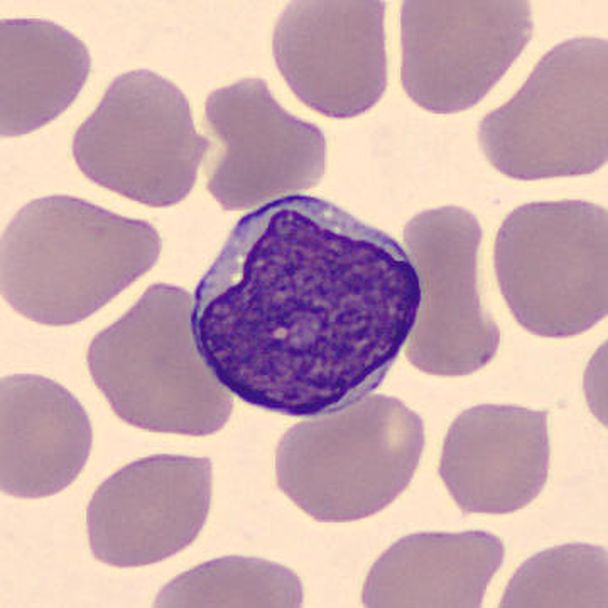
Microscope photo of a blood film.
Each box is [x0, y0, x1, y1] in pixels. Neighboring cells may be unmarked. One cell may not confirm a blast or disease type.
Marginal zone lymphoma cell: [191, 192, 425, 420]